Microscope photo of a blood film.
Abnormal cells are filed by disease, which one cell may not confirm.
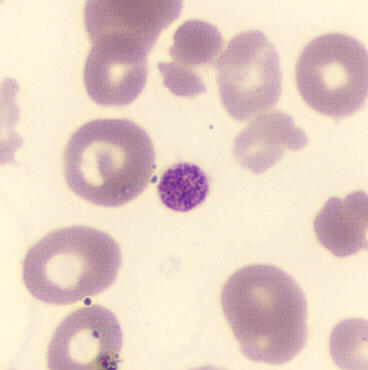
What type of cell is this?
The cell is a giant platelet.